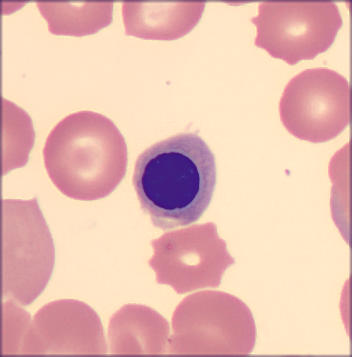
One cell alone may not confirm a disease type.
Stained blood film.
Cell type: erythroblast.